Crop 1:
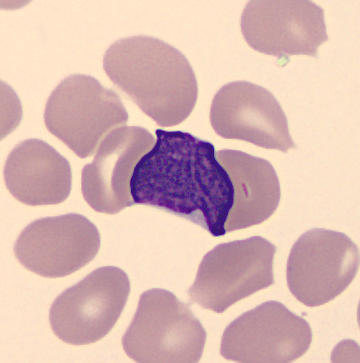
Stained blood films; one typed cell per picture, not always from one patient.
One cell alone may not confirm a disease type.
Follicular lymphoma cell.
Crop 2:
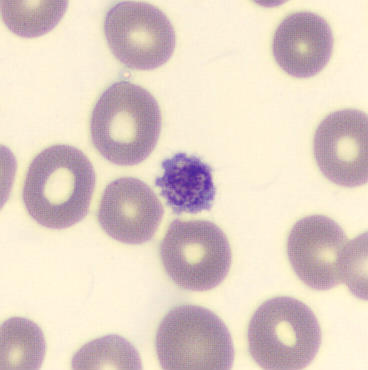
Giant platelet.
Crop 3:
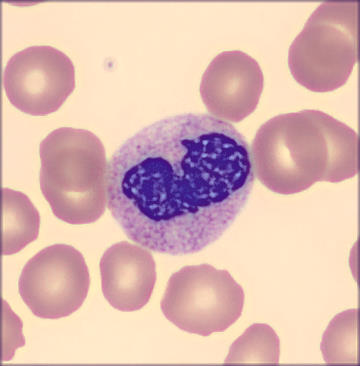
Neutrophil.